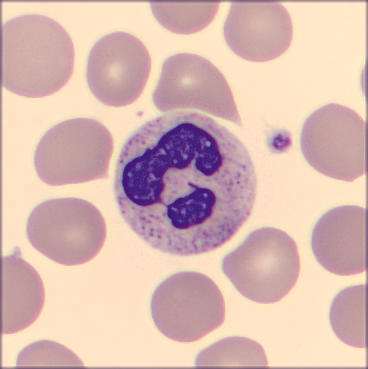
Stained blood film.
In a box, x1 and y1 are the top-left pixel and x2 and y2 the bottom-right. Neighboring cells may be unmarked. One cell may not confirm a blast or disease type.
Neutrophil: x1=113 y1=107 x2=257 y2=257